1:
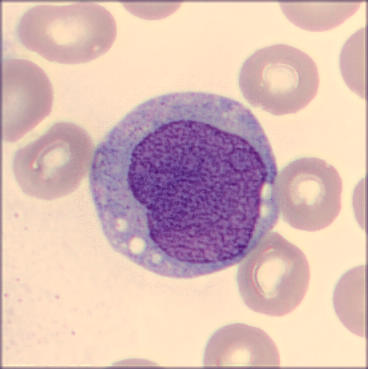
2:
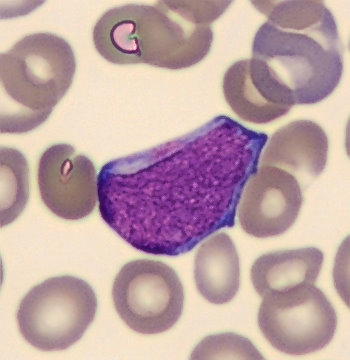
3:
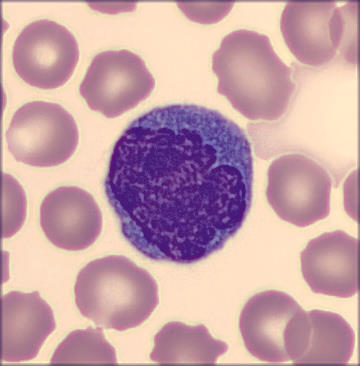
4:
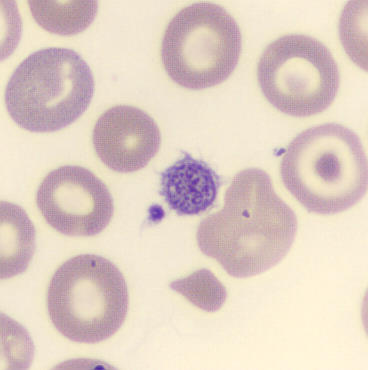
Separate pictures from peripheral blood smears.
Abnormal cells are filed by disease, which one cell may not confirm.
1: monoblast
2: myeloblast
3: hyperbasophilic/activated lymphocyte
4: giant platelet